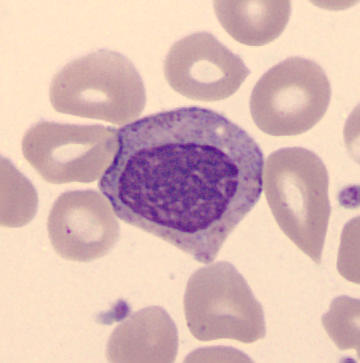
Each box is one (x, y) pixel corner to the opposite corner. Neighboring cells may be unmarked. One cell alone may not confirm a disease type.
Blood smear, cell morphology.
(99, 104) to (264, 262): myelocyte